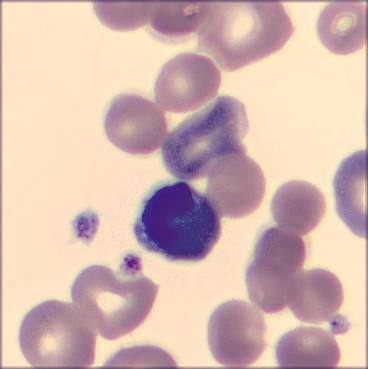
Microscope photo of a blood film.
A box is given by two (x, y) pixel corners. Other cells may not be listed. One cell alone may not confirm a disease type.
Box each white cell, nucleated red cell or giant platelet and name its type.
Erythroblast: (131, 179)-(220, 262)